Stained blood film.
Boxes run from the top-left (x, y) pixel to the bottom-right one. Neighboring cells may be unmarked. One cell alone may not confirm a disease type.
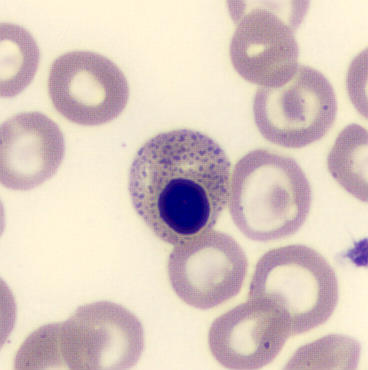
Erythroblast: (127, 125) to (230, 245)